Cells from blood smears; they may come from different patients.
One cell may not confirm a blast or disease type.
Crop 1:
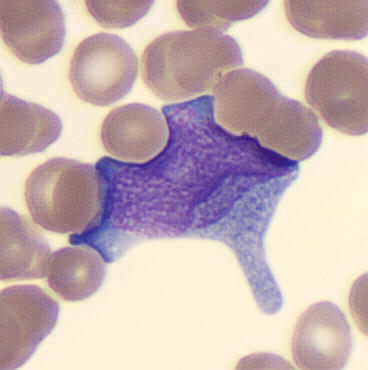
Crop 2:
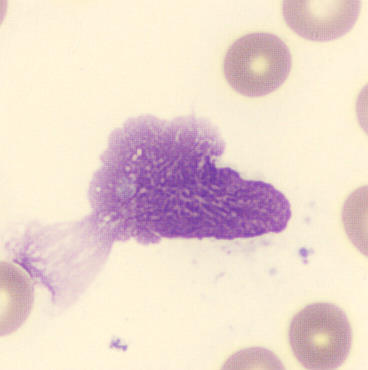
Crop 1: myeloblast
Crop 2: lysed cell